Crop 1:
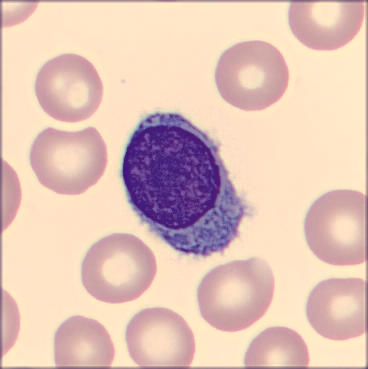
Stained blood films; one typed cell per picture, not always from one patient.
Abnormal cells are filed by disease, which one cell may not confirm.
Marginal zone lymphoma cell.
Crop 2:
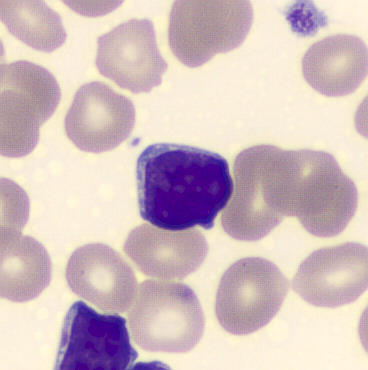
Chronic lymphocytic leukemia cell.
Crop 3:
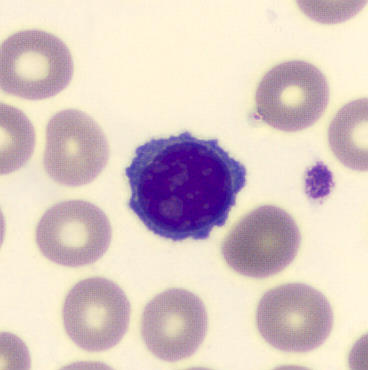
Lymphocyte.